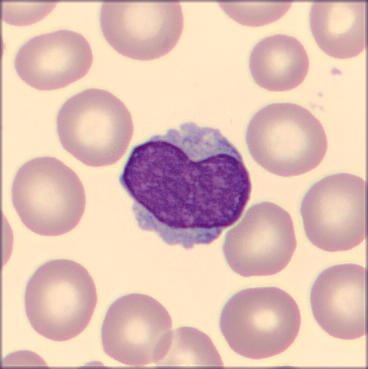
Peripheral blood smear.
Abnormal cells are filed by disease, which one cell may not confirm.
Cell type: lymphocyte.